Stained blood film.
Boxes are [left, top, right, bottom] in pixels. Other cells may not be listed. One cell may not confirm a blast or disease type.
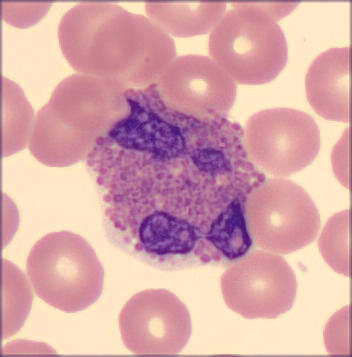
[86, 87, 259, 272]: eosinophil